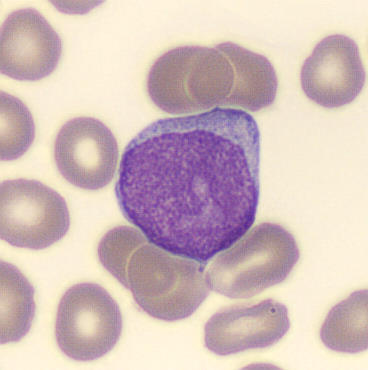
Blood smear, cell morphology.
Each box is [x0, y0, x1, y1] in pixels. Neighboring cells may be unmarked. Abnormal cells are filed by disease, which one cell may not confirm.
[114, 105, 265, 263]: undifferentiated blast